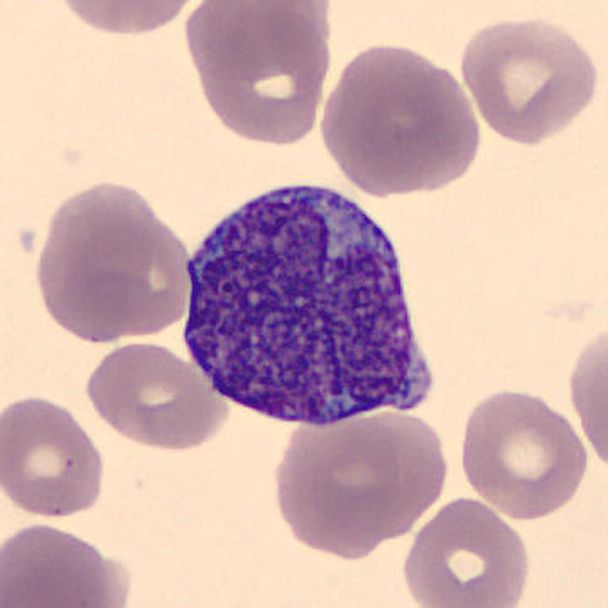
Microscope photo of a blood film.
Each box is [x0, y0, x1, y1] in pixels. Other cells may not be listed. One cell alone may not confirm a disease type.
[182, 182, 432, 430]: myeloblast